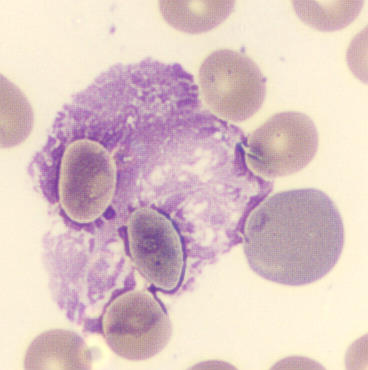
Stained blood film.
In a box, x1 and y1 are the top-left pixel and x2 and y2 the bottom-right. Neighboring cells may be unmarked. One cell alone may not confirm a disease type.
Lysed cell: x1=32 y1=56 x2=269 y2=322